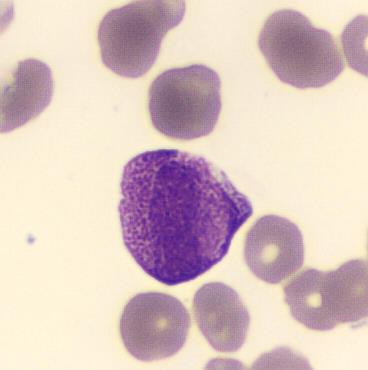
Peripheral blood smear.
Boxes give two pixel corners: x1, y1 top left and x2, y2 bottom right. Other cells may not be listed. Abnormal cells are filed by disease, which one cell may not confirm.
x1=112 y1=144 x2=251 y2=287: acute promyelocytic leukemia (AML-M3) cell